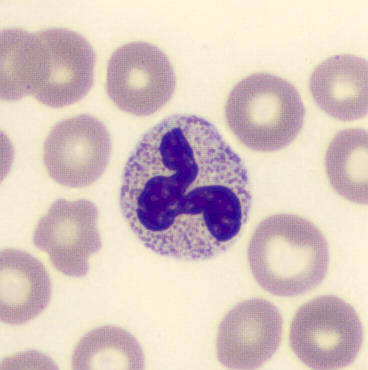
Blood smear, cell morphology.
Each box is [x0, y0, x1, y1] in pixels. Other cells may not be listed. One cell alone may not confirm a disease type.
Neutrophil: [116, 111, 256, 264]